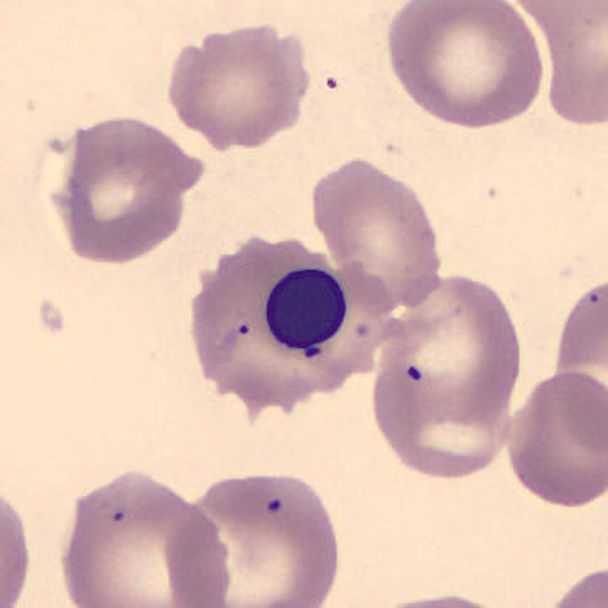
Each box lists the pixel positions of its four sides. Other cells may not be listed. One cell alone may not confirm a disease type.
Microscope photo of a blood film.
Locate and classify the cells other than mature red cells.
Erythroblast: left=192, top=233, right=376, bottom=413